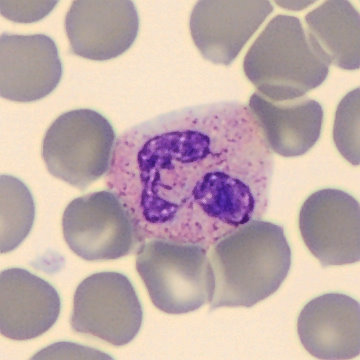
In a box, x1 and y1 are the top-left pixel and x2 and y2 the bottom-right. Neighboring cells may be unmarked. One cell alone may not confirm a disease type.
Blood smear, cell morphology.
Neutrophil: x1=107 y1=98 x2=275 y2=254